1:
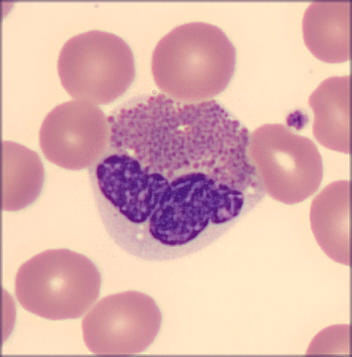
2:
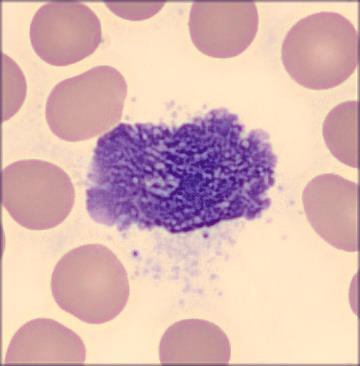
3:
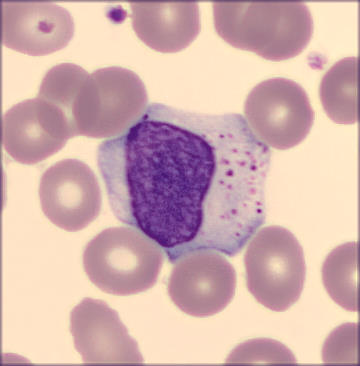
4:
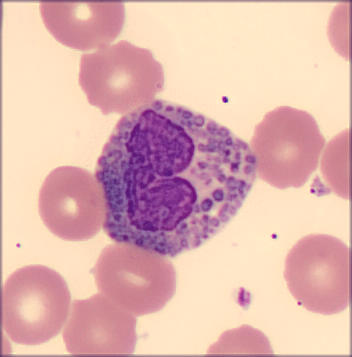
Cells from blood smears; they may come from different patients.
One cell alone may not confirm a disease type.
1: eosinophil
2: lysed cell
3: large granular lymphocyte
4: eosinophil